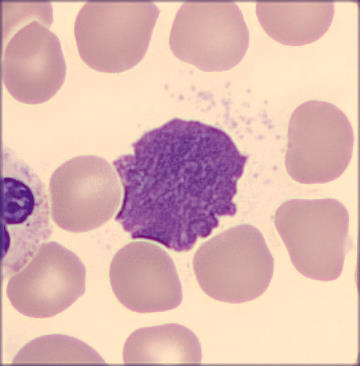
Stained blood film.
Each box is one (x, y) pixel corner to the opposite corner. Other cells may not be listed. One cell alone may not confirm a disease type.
(110, 118) to (245, 253): lysed cell